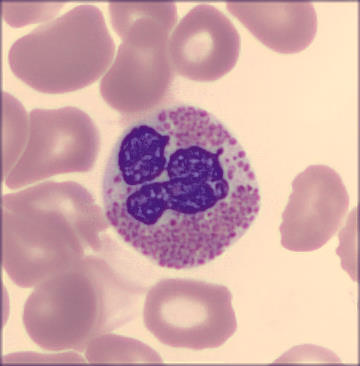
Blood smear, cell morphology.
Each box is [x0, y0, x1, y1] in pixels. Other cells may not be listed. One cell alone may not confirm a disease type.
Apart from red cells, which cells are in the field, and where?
Eosinophil: [100, 103, 261, 270]